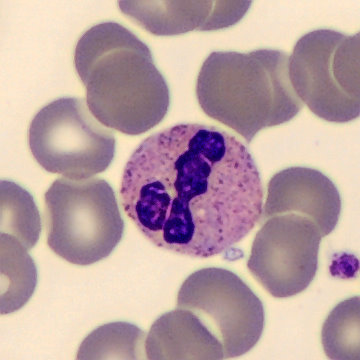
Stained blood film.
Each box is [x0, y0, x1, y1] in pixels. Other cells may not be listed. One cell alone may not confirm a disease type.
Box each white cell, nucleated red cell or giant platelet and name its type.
Neutrophil: [117, 119, 264, 260]